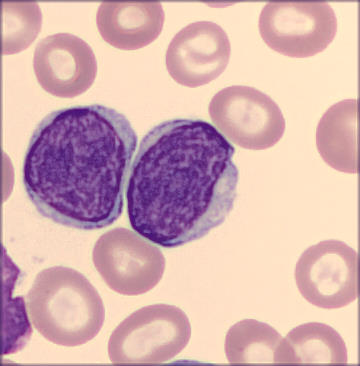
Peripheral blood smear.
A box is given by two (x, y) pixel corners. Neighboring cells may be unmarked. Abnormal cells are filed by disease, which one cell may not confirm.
(20, 102)-(135, 232): chronic lymphocytic leukemia cell
(124, 117)-(239, 248): chronic lymphocytic leukemia cell